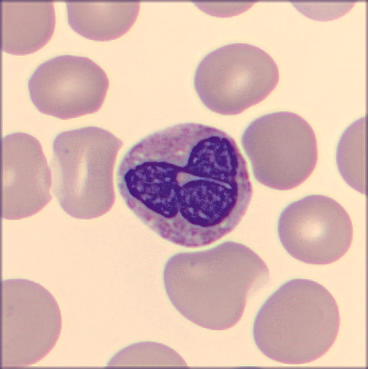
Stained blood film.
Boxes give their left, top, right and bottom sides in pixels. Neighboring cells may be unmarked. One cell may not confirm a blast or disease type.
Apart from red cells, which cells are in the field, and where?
Neutrophil: left=117, top=120, right=254, bottom=250